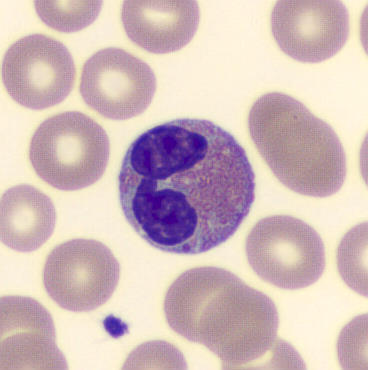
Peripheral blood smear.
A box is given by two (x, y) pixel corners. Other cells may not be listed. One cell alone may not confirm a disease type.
Eosinophil: (114, 115)-(258, 260)